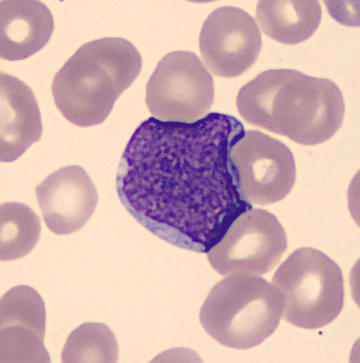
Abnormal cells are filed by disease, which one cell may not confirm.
Peripheral blood smear.
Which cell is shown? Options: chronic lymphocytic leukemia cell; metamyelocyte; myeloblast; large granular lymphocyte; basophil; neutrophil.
Myeloblast.